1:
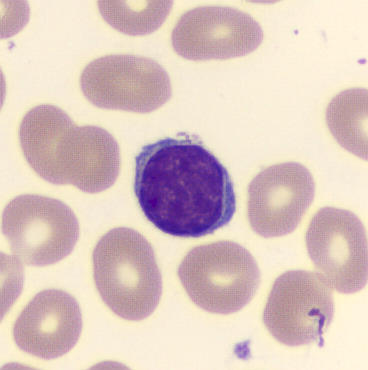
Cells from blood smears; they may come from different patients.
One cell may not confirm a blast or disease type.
Chronic lymphocytic leukemia cell.
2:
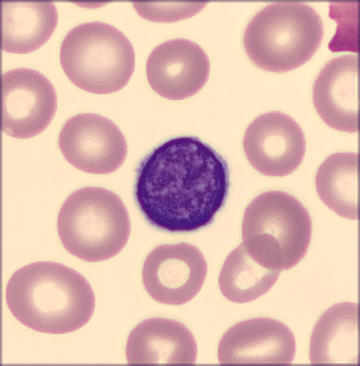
Chronic lymphocytic leukemia cell.
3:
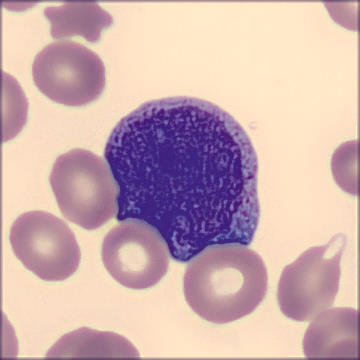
Acute promyelocytic leukemia (AML-M3) cell.
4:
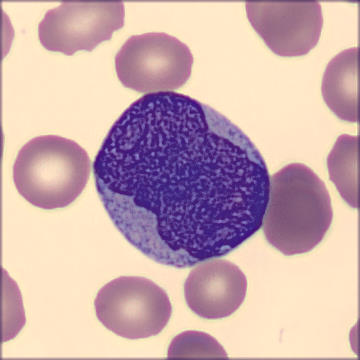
Acute promyelocytic leukemia (AML-M3) cell.